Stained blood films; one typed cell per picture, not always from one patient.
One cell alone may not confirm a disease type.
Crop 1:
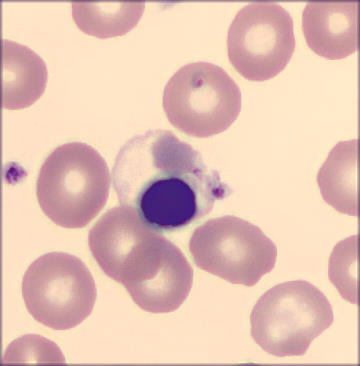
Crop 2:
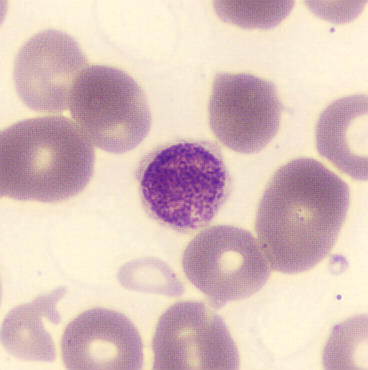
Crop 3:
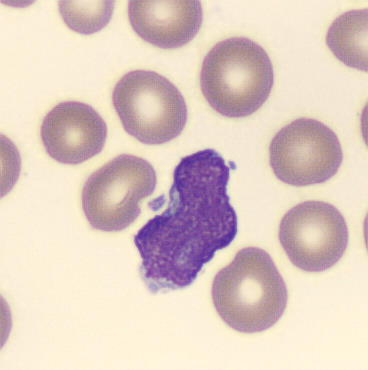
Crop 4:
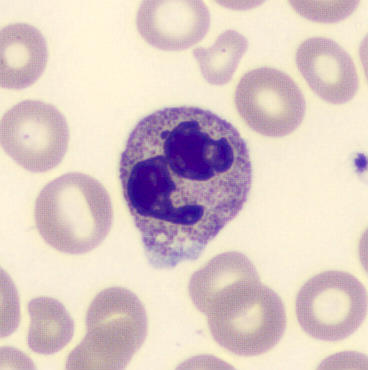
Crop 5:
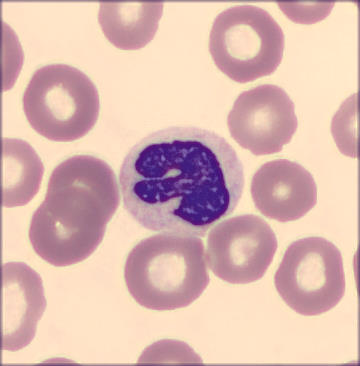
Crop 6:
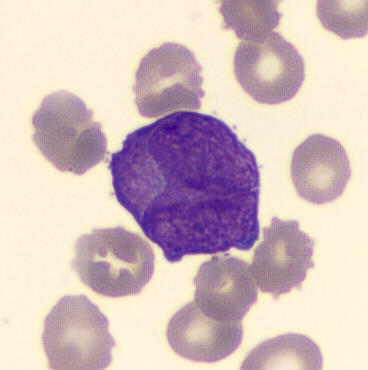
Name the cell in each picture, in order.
Crop 1: erythroblast
Crop 2: giant platelet
Crop 3: undifferentiated blast
Crop 4: neutrophil
Crop 5: neutrophil
Crop 6: acute promyelocytic leukemia (AML-M3) cell